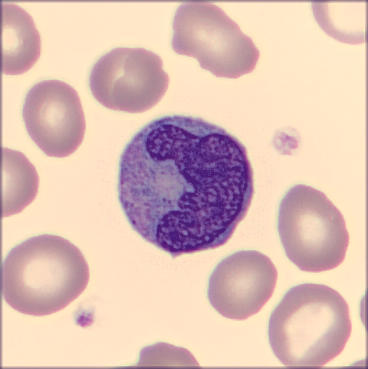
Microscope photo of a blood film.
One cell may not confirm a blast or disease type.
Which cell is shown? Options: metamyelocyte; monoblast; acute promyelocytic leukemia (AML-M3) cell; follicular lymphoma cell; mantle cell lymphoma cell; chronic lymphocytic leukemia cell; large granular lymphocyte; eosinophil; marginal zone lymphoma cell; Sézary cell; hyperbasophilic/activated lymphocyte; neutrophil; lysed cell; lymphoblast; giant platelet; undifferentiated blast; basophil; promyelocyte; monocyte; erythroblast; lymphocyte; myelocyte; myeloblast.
Monocyte.